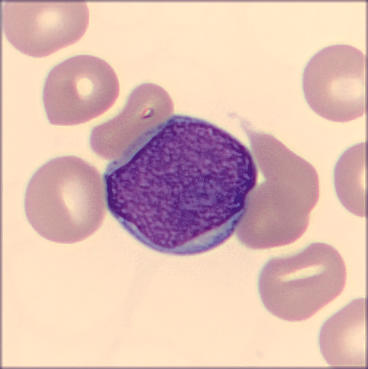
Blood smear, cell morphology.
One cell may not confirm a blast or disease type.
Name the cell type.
The cell is a lymphoblast.